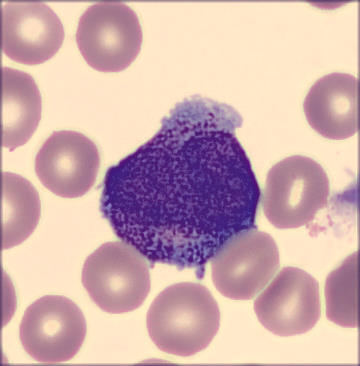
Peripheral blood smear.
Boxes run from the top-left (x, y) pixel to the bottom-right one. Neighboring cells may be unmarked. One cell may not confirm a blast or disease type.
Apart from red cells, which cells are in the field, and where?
Acute promyelocytic leukemia (AML-M3) cell: (98, 98) to (261, 272)